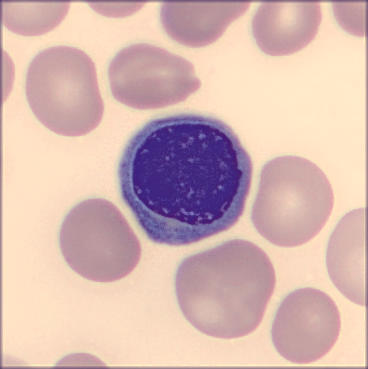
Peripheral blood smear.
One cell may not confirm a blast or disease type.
The cell is an erythroblast.